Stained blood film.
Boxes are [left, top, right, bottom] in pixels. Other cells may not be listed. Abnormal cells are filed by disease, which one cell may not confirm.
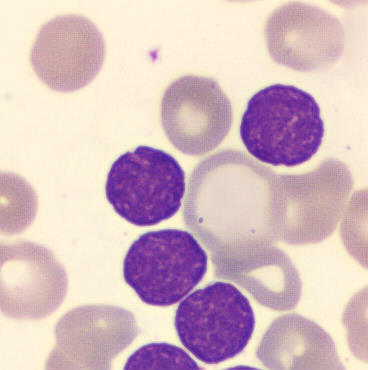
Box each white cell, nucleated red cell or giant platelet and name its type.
Follicular lymphoma cell: [103, 142, 185, 227]
Follicular lymphoma cell: [120, 226, 206, 305]
Follicular lymphoma cell: [172, 282, 255, 365]
Follicular lymphoma cell: [237, 81, 324, 167]
4 cells are marked: follicular lymphoma cell (4).